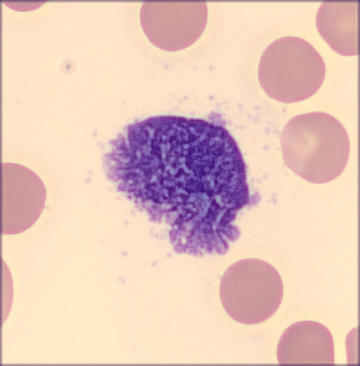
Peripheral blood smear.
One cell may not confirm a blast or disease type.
Lysed cell.